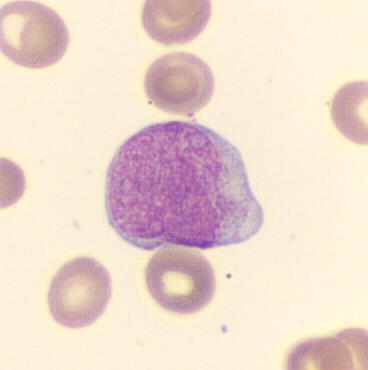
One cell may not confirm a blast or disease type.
Microscope photo of a blood film.
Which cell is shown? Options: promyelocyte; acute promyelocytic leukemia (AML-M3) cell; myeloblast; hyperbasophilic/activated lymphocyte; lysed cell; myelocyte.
Acute promyelocytic leukemia (AML-M3) cell.